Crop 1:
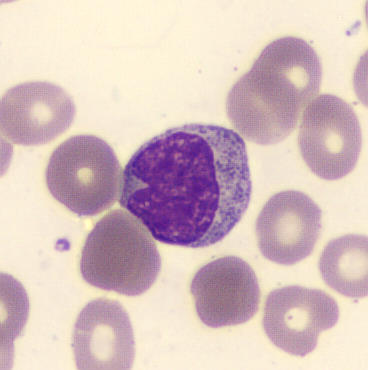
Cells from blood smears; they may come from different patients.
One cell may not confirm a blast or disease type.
Metamyelocyte.
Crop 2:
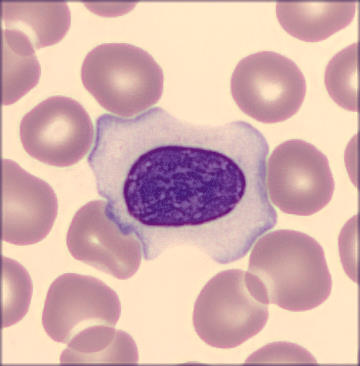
Hyperbasophilic/activated lymphocyte.
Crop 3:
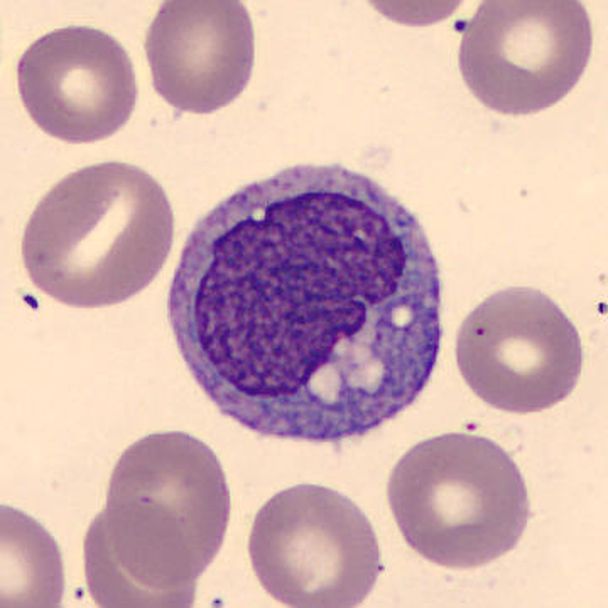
Monocyte.
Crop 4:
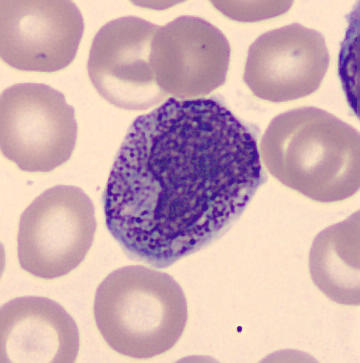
Promyelocyte.